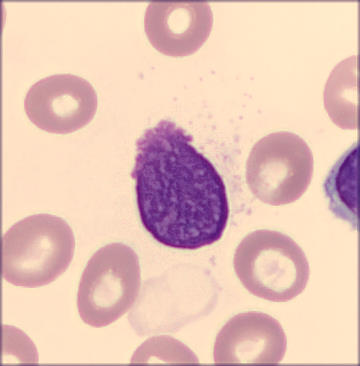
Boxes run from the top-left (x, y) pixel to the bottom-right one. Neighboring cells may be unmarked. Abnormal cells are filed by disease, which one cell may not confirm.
Peripheral blood smear.
Chronic lymphocytic leukemia cell: (322, 134) to (360, 237)